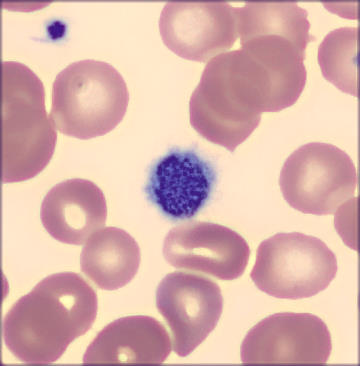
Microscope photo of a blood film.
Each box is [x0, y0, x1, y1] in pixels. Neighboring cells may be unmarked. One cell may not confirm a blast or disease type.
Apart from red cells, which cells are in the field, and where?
Giant platelet: [139, 147, 218, 220]